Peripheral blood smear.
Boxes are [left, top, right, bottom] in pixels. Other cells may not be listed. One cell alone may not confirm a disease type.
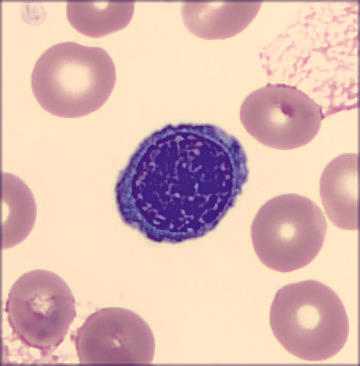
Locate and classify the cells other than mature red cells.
Erythroblast: [114, 118, 250, 246]